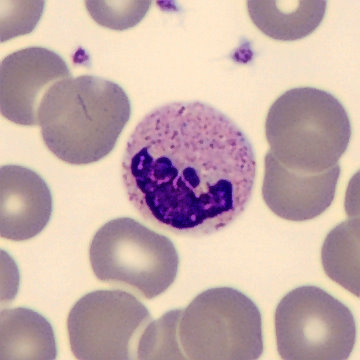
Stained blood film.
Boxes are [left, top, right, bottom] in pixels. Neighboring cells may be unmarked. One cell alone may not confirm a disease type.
[121, 97, 257, 239]: neutrophil